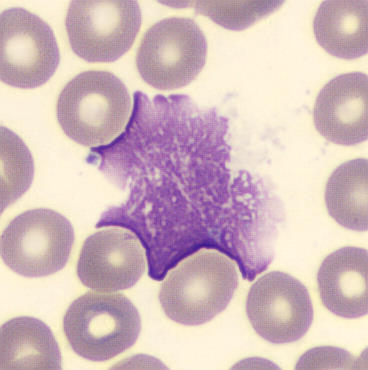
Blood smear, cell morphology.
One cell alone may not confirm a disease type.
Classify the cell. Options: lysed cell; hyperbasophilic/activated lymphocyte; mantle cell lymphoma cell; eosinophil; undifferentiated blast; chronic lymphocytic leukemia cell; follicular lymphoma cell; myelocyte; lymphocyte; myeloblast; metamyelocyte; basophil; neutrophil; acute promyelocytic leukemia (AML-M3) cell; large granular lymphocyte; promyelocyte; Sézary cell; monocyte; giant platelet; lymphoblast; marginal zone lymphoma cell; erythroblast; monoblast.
Lysed cell.